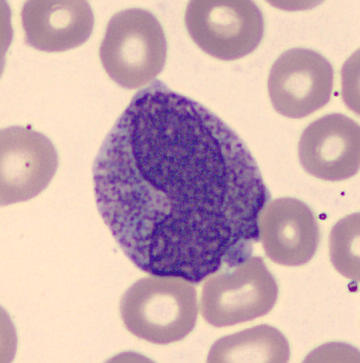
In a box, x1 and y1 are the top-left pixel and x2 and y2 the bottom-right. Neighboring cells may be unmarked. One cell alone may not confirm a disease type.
Microscope photo of a blood film.
x1=90 y1=78 x2=264 y2=287: promyelocyte